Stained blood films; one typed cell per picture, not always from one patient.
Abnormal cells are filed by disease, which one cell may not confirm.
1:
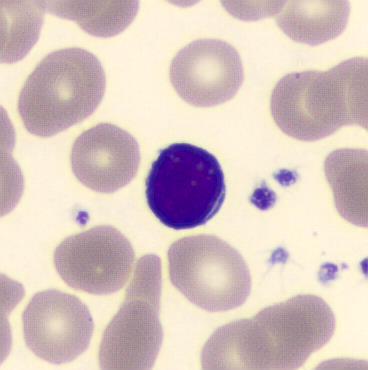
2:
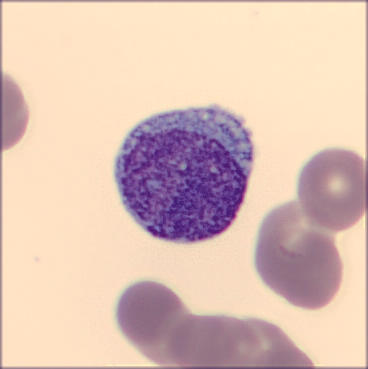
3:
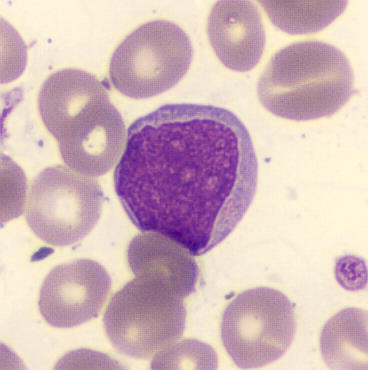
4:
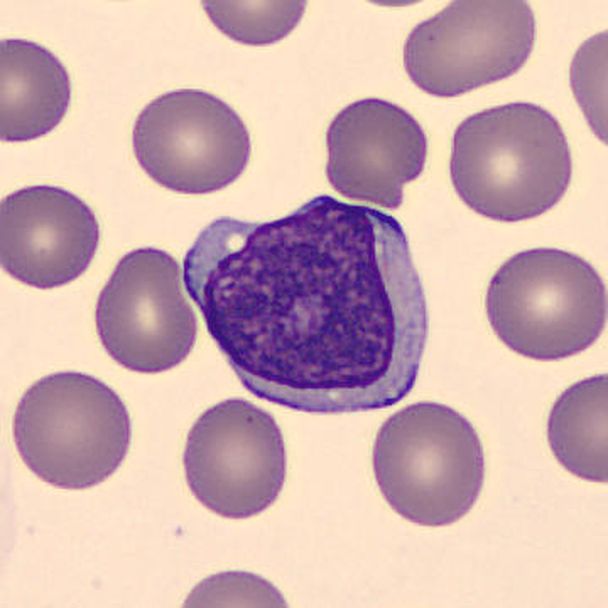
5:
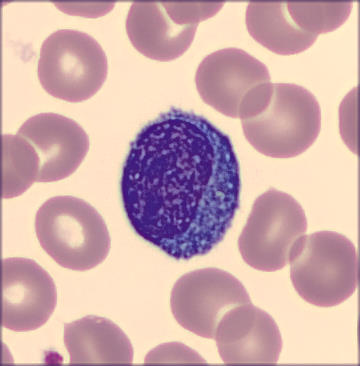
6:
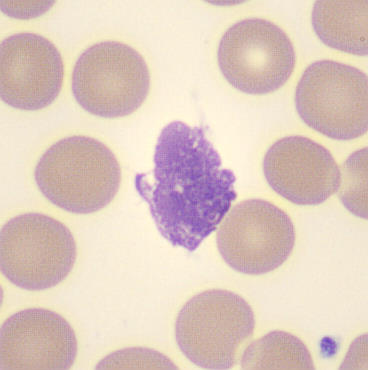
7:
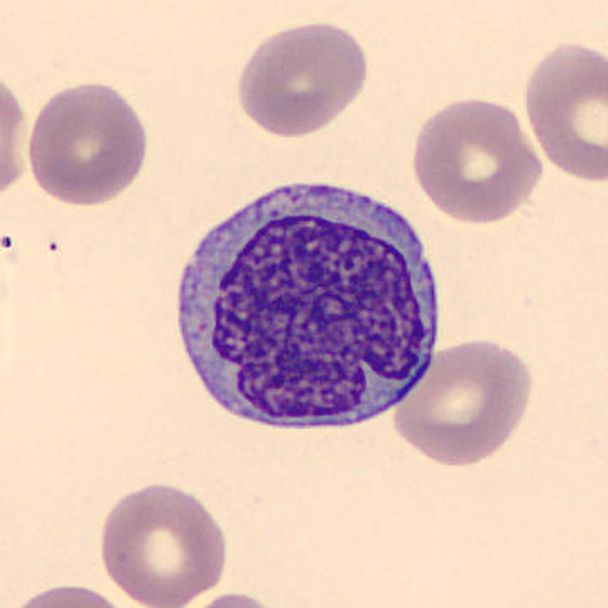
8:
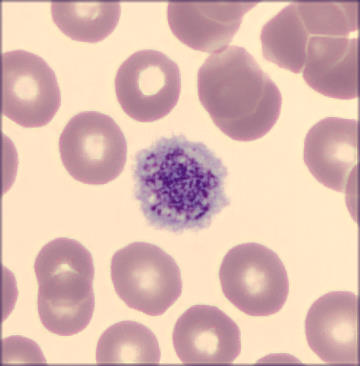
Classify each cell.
1: chronic lymphocytic leukemia cell
2: myeloblast
3: myeloblast
4: marginal zone lymphoma cell
5: hyperbasophilic/activated lymphocyte
6: lysed cell
7: monoblast
8: giant platelet